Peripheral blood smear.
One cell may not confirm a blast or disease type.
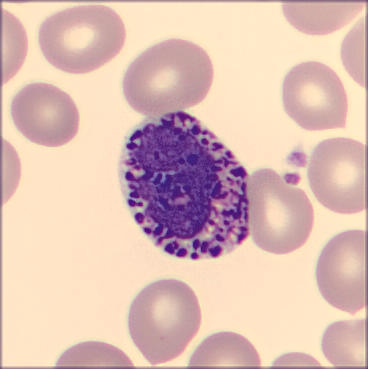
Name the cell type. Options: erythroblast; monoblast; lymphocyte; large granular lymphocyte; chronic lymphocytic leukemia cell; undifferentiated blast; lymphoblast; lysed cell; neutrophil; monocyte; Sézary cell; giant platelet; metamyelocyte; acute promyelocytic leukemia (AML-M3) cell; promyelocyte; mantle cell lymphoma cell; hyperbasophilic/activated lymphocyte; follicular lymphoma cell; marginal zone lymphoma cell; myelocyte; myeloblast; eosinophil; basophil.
Basophil.